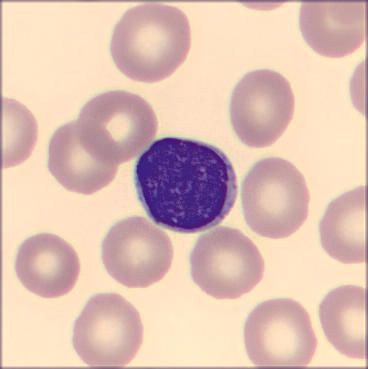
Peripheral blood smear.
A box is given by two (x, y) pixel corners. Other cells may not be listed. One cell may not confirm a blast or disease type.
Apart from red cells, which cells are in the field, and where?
Chronic lymphocytic leukemia cell: (132, 134)-(238, 233)